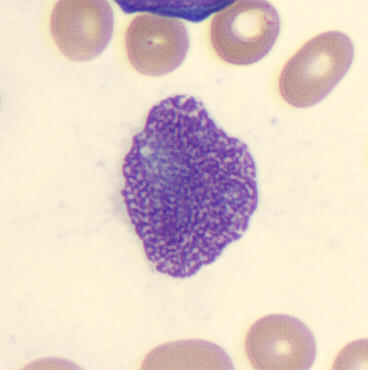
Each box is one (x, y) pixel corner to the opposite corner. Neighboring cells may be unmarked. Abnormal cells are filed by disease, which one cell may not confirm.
Microscope photo of a blood film.
Lysed cell: (115, 89) to (263, 280)